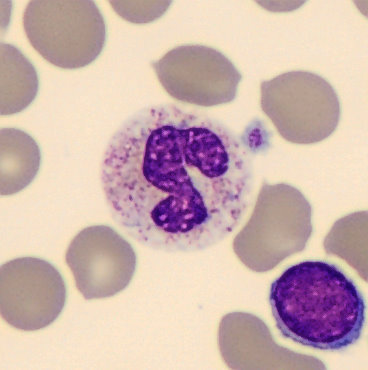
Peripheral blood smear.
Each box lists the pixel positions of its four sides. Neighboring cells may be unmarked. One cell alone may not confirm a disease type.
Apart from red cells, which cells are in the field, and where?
Neutrophil: left=97, top=102, right=251, bottom=255
Lymphocyte: left=269, top=257, right=365, bottom=351